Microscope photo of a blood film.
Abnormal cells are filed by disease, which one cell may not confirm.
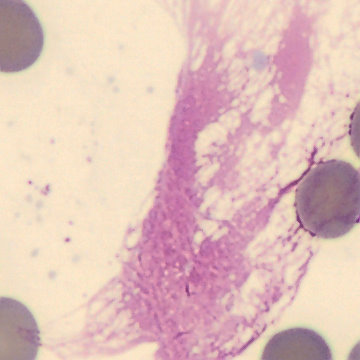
Lysed cell.